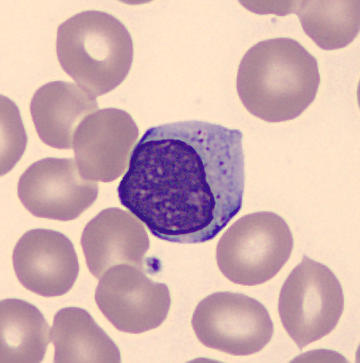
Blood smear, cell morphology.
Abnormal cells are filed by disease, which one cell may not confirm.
Cell type: large granular lymphocyte.